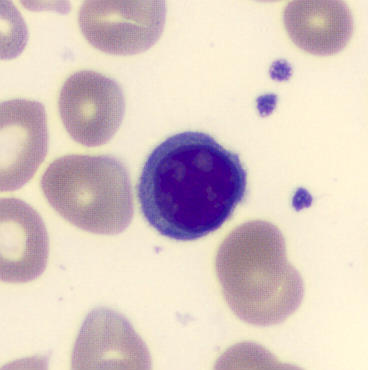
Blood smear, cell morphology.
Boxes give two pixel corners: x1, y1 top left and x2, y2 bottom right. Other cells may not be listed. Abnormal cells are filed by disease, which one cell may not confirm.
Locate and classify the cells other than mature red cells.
Lymphocyte: x1=134 y1=126 x2=248 y2=242